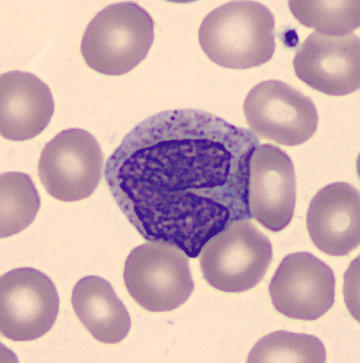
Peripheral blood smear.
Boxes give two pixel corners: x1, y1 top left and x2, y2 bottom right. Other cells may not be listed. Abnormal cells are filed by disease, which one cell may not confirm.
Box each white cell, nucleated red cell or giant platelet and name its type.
Metamyelocyte: x1=102 y1=106 x2=255 y2=259